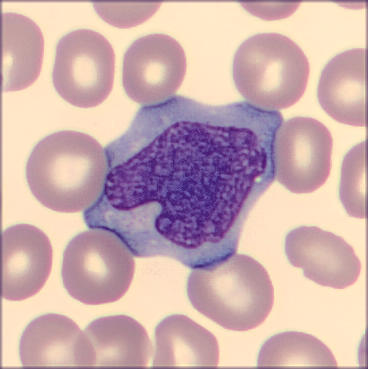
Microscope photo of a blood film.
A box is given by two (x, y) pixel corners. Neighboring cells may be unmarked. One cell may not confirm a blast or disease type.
(81, 93)-(284, 270): hyperbasophilic/activated lymphocyte